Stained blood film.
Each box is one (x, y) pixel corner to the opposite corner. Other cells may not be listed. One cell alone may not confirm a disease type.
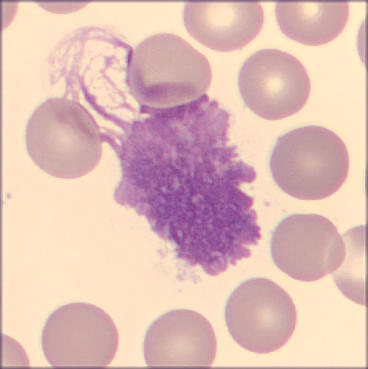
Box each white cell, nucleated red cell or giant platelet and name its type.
Lysed cell: (113, 96) to (258, 280)